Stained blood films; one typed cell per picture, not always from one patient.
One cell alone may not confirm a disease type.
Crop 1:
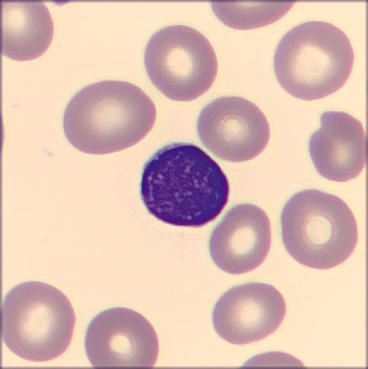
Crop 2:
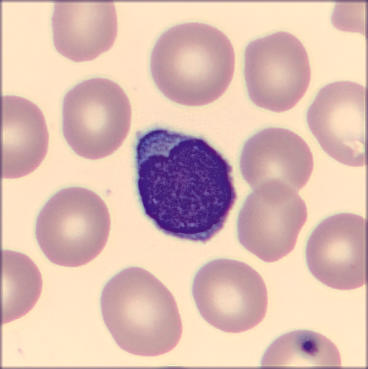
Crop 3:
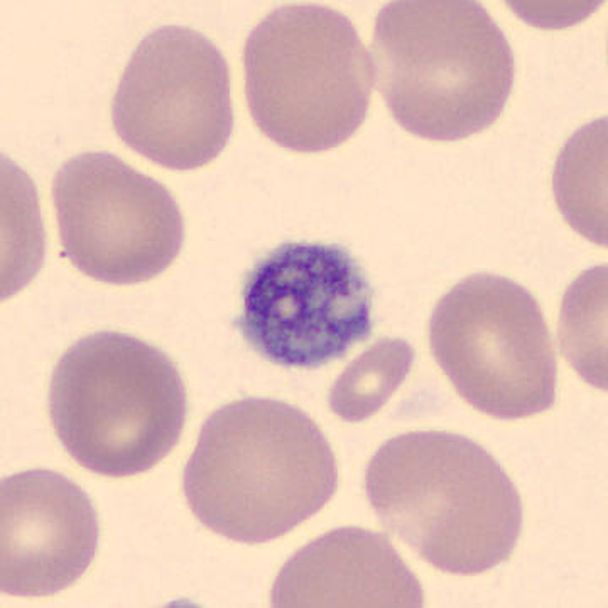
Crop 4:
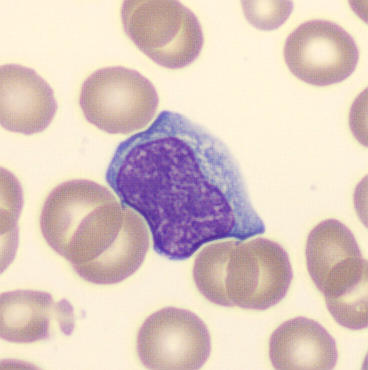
Crop 1: lymphoblast
Crop 2: lymphocyte
Crop 3: giant platelet
Crop 4: hyperbasophilic/activated lymphocyte